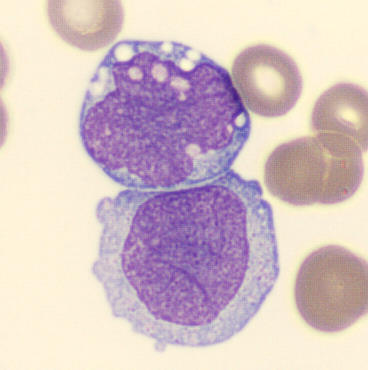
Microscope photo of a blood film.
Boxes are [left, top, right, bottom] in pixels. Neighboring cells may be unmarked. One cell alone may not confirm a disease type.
Monoblast: [72, 24, 300, 176]
Monoblast: [90, 155, 283, 351]